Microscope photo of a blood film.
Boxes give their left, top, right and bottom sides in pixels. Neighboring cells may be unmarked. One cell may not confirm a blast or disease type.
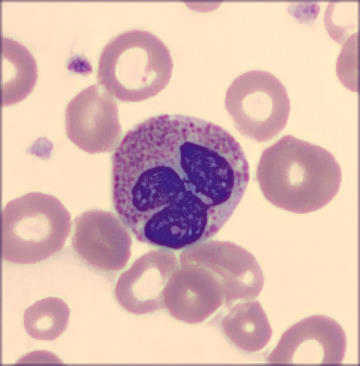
Eosinophil: left=110, top=111, right=250, bottom=250